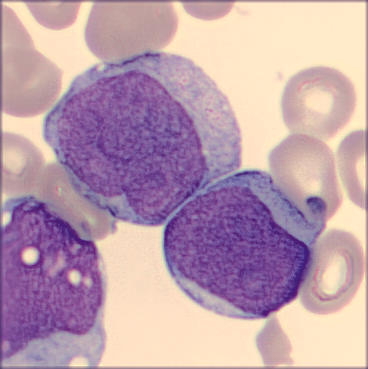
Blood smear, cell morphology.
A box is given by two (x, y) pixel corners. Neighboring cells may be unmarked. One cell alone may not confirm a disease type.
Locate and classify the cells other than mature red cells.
3 cells are marked: monoblast (2) and lymphocyte (1).
Lymphocyte: (0, 205)-(120, 357)
Monoblast: (40, 49)-(243, 228)
Monoblast: (160, 169)-(321, 323)